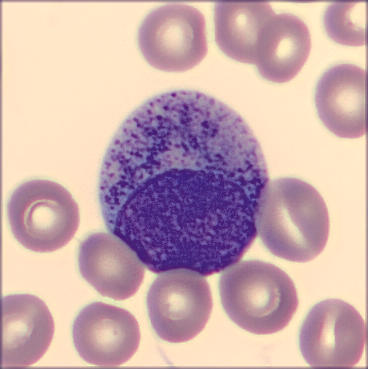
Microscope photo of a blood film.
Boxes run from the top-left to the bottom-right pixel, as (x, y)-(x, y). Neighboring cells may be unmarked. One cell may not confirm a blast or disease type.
Promyelocyte: (96, 86)-(270, 279)